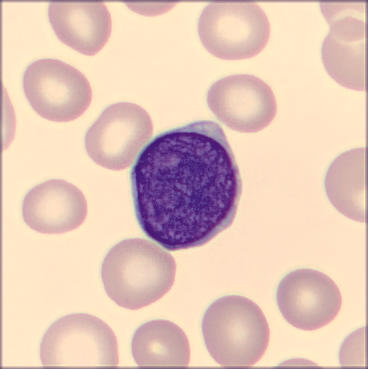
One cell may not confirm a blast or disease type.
Microscope photo of a blood film.
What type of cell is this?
Sézary cell.